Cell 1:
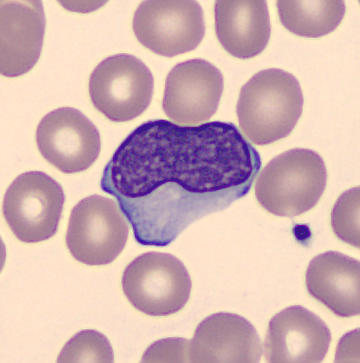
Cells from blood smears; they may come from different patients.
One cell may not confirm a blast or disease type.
Hyperbasophilic/activated lymphocyte.
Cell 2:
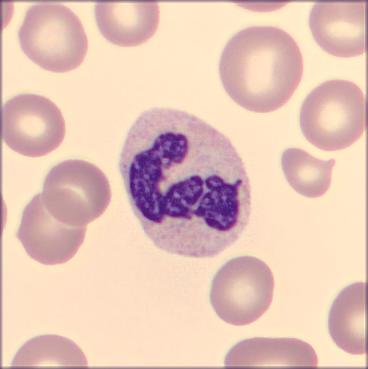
Neutrophil.